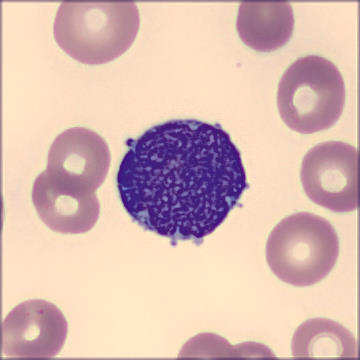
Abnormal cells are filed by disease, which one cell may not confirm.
Stained blood film.
Cell type: undifferentiated blast.